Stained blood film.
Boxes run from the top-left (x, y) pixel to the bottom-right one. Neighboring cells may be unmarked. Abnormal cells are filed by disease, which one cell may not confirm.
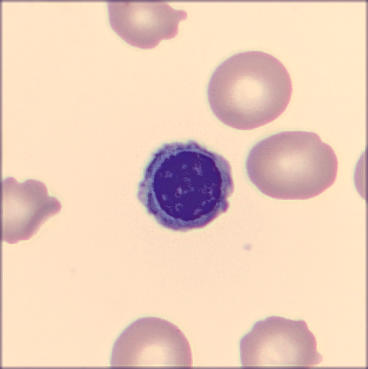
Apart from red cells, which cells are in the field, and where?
Erythroblast: (138, 135) to (233, 233)